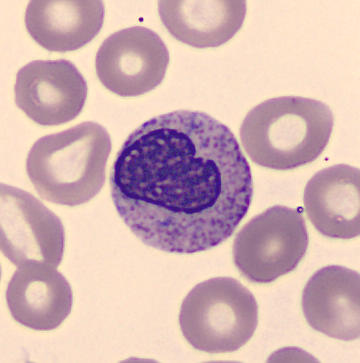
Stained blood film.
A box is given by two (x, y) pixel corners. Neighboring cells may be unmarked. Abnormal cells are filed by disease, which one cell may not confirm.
(109, 106)-(253, 254): metamyelocyte